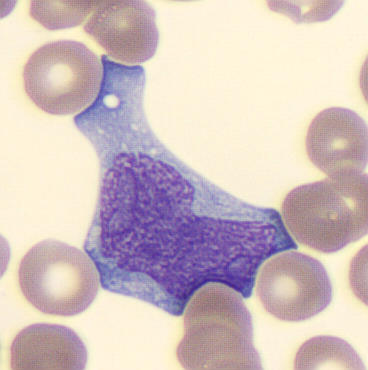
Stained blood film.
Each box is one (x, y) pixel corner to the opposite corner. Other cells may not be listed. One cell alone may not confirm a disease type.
Hyperbasophilic/activated lymphocyte: (68, 77) to (278, 294)